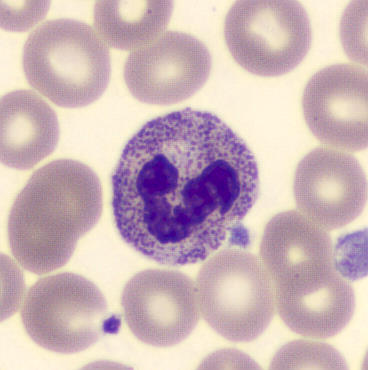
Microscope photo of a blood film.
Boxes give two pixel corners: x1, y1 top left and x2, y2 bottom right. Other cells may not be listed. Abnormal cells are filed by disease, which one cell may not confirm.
Neutrophil: x1=107 y1=106 x2=260 y2=267